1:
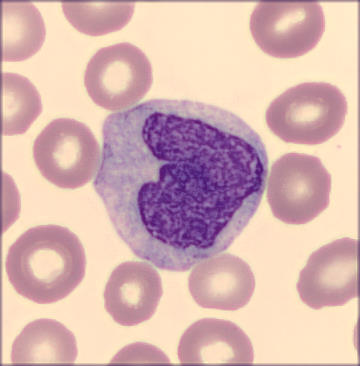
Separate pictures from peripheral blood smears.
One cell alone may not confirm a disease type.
Monocyte.
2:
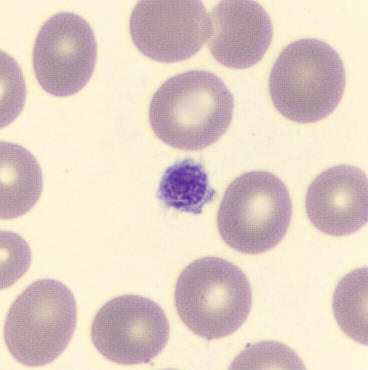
Giant platelet.